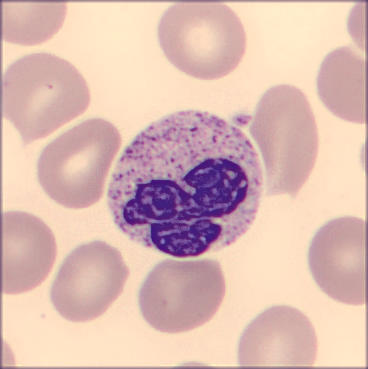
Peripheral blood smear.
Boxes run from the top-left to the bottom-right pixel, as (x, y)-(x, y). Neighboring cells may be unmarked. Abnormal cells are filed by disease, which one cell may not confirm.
Neutrophil: (106, 106)-(264, 258)